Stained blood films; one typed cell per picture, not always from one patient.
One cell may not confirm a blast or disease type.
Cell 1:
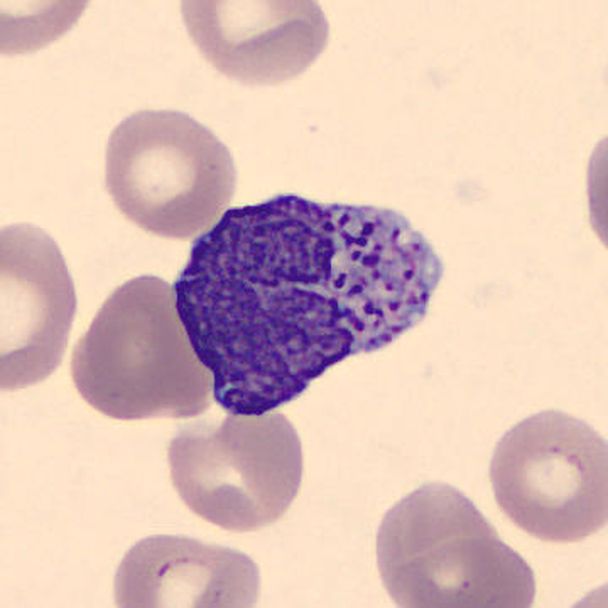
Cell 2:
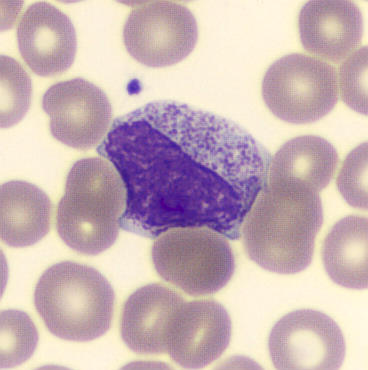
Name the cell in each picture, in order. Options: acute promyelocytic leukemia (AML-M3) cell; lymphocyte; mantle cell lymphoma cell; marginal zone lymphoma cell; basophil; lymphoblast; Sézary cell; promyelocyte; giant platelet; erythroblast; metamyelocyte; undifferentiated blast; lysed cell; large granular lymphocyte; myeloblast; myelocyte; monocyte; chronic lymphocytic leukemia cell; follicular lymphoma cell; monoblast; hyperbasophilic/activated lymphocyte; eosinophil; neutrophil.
Cell 1: myeloblast
Cell 2: myelocyte